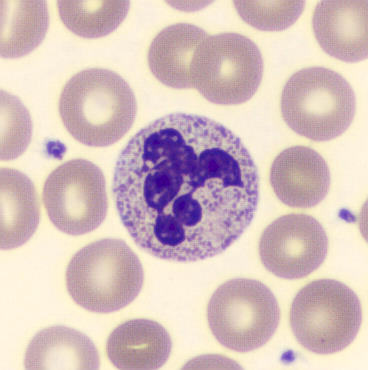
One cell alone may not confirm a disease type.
Stained blood film.
Cell type: neutrophil.